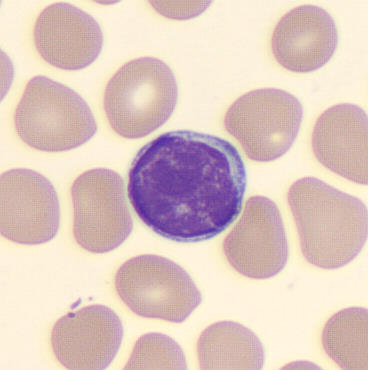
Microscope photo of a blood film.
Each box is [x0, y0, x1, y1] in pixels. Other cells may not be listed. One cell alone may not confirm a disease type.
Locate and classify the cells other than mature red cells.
Chronic lymphocytic leukemia cell: [125, 125, 248, 243]